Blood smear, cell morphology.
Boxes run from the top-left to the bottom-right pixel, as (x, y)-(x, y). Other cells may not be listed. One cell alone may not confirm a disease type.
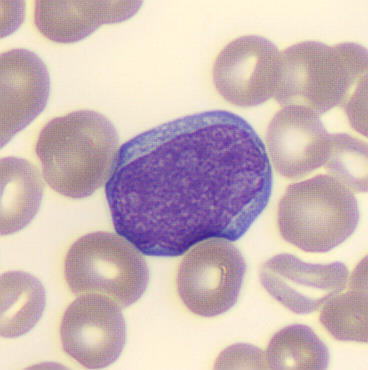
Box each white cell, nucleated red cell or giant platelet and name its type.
Undifferentiated blast: (103, 105)-(276, 259)